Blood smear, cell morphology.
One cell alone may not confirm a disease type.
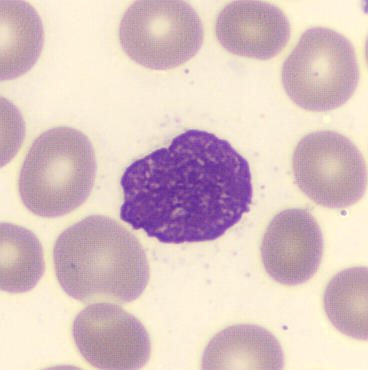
Classified as a lysed cell.